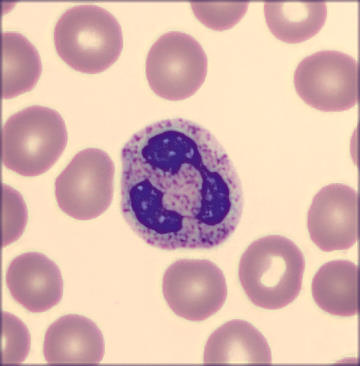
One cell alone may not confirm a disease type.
Blood smear, cell morphology.
Cell type: neutrophil.